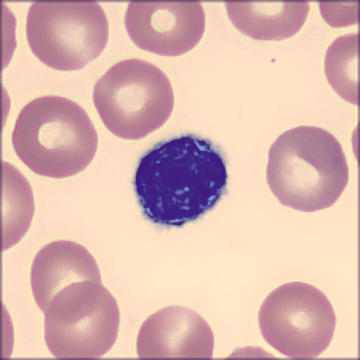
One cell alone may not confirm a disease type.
Stained blood film.
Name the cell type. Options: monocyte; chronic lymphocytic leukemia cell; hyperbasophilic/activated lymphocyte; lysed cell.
Chronic lymphocytic leukemia cell.